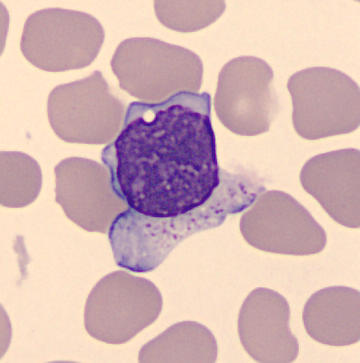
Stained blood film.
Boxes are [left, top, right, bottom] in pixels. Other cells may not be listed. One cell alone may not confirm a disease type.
Large granular lymphocyte: [104, 86, 232, 273]